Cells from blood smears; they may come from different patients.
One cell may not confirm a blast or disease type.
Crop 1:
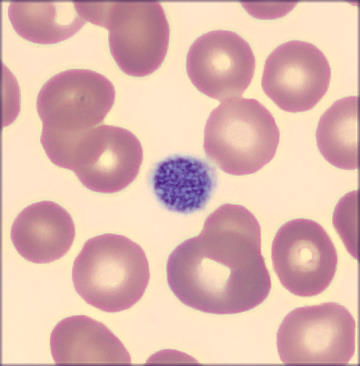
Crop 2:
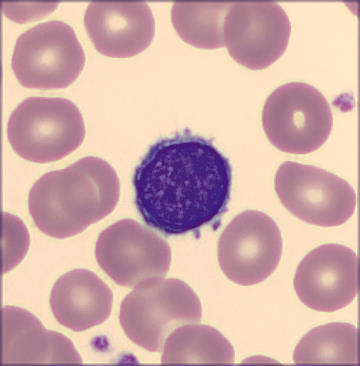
Crop 1: giant platelet
Crop 2: lymphocyte